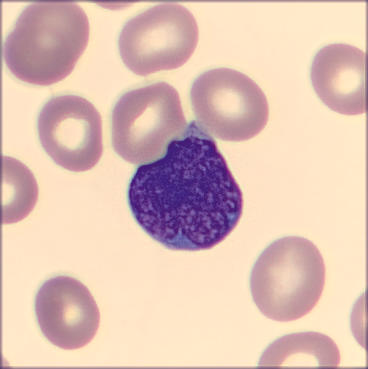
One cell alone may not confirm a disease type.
Peripheral blood smear.
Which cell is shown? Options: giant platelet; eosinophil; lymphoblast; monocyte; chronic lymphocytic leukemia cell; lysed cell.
Lymphoblast.